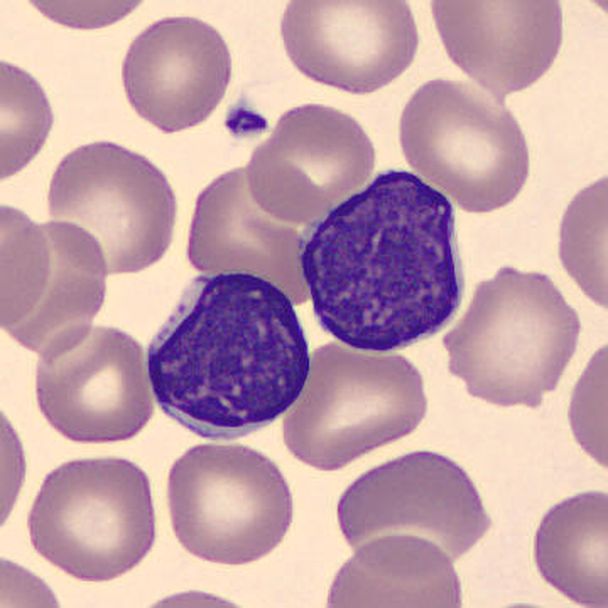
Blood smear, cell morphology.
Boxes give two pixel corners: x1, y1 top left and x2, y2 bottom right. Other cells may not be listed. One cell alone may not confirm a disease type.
x1=146 y1=267 x2=309 y2=439: chronic lymphocytic leukemia cell
x1=302 y1=168 x2=460 y2=352: chronic lymphocytic leukemia cell